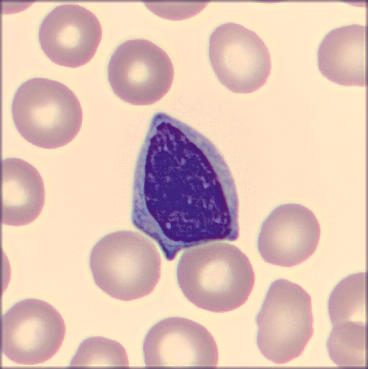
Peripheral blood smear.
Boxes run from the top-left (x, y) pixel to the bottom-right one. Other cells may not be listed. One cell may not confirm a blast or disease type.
(129, 112) to (240, 259): chronic lymphocytic leukemia cell